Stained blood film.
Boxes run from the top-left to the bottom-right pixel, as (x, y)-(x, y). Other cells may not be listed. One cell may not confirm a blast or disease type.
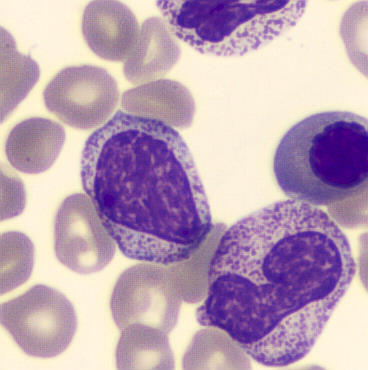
3 cells are marked: myelocyte (1), neutrophil (1) and erythroblast (1).
Myelocyte: (78, 110)-(216, 265)
Neutrophil: (198, 165)-(351, 368)
Erythroblast: (276, 98)-(368, 207)